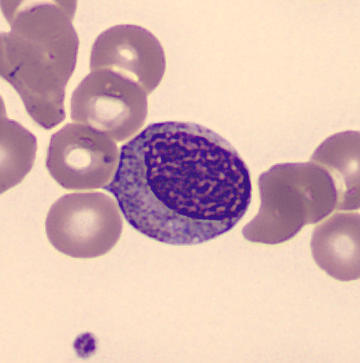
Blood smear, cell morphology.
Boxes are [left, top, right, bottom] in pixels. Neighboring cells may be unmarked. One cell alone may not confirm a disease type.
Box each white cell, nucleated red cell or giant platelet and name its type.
Myelocyte: [108, 118, 253, 248]